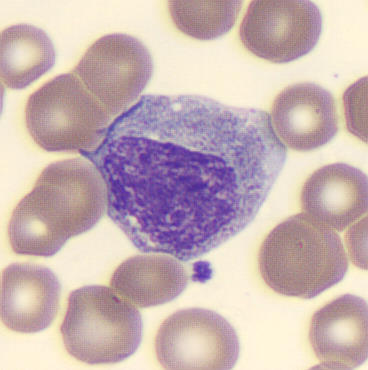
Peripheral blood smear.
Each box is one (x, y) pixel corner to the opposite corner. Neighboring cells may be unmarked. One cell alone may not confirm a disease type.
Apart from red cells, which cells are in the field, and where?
Promyelocyte: (85, 86) to (286, 261)